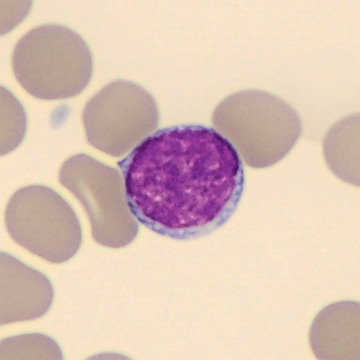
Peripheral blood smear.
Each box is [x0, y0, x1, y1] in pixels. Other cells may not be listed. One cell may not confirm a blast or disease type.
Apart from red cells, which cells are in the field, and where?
Chronic lymphocytic leukemia cell: [121, 120, 249, 245]